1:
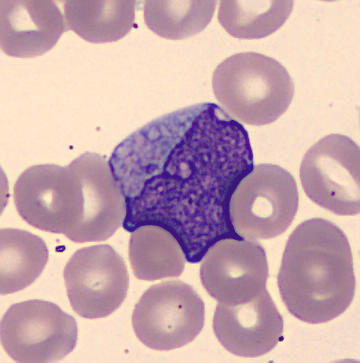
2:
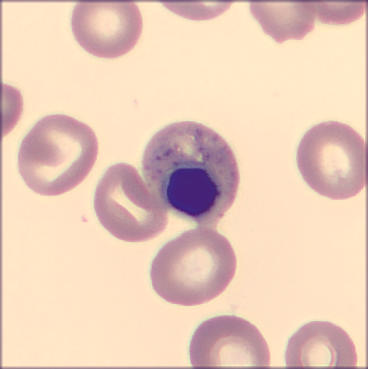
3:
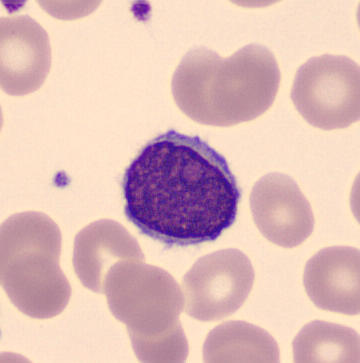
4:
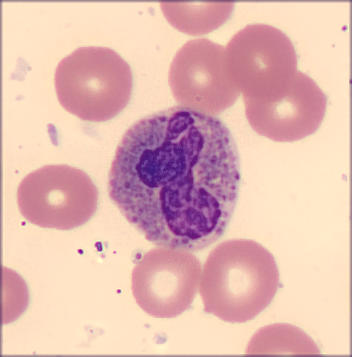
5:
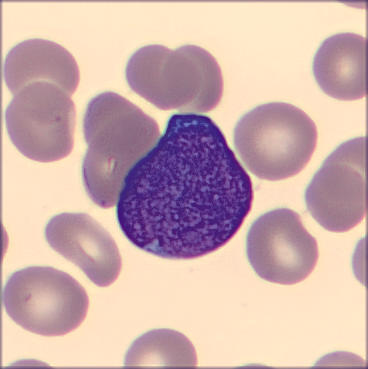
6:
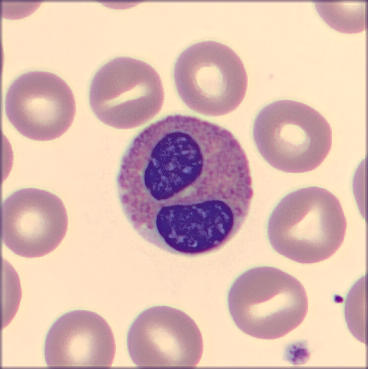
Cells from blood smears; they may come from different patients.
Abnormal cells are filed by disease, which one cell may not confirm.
1: myeloblast
2: erythroblast
3: marginal zone lymphoma cell
4: eosinophil
5: undifferentiated blast
6: eosinophil